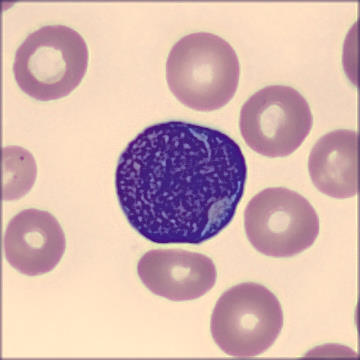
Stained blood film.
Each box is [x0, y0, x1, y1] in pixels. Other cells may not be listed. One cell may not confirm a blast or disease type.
[113, 117, 249, 248]: undifferentiated blast